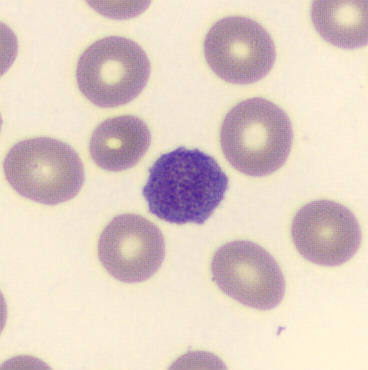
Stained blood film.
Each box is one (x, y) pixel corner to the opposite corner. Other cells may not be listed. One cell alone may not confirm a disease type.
Giant platelet: (140, 144) to (231, 225)